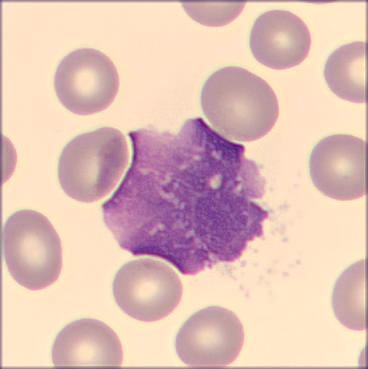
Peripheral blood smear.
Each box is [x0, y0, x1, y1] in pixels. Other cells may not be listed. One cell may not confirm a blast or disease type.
Lysed cell: [99, 117, 267, 276]